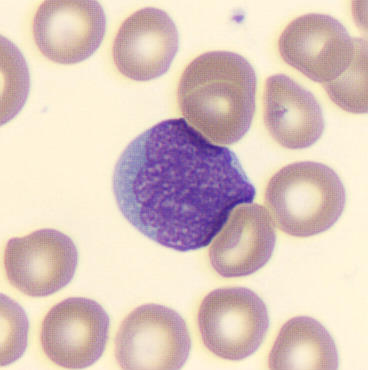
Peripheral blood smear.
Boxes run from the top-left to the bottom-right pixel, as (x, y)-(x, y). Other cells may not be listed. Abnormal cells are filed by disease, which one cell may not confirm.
Lymphoblast: (109, 116)-(255, 254)